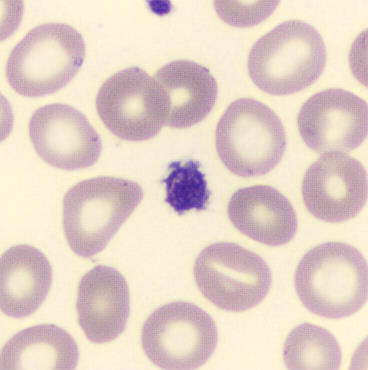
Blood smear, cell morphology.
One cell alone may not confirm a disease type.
Classified as a giant platelet.